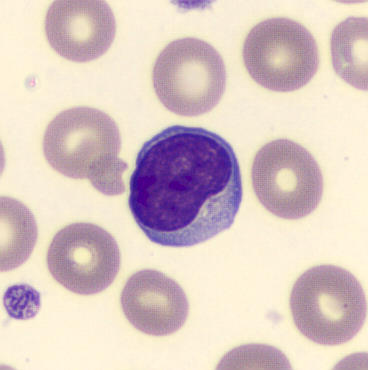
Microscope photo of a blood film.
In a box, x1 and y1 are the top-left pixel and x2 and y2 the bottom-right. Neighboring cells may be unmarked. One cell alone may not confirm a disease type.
Lymphocyte: x1=127 y1=122 x2=245 y2=250